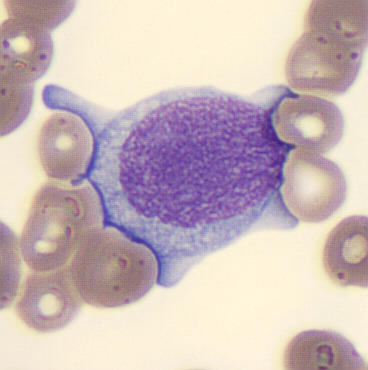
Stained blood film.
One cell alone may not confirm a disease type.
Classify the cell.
Undifferentiated blast.